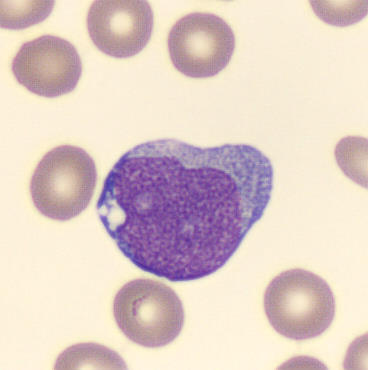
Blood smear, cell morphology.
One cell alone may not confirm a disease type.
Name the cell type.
Undifferentiated blast.